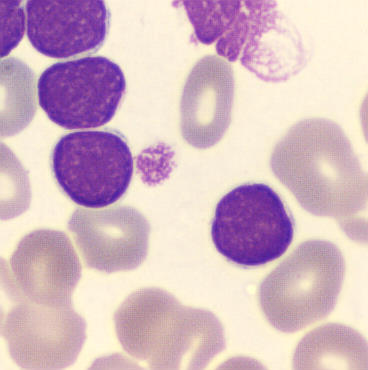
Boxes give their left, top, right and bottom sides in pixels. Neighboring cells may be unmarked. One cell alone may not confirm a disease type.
Blood smear, cell morphology.
Follicular lymphoma cell: left=32, top=49, right=151, bottom=124
Follicular lymphoma cell: left=34, top=117, right=133, bottom=211
Follicular lymphoma cell: left=204, top=170, right=294, bottom=267
3 cells are marked: follicular lymphoma cell (3).